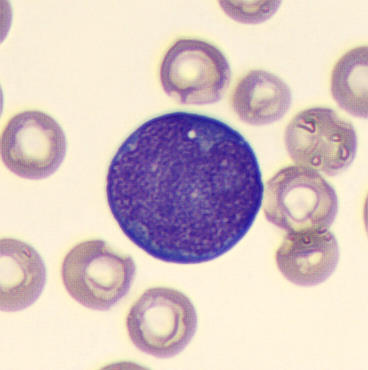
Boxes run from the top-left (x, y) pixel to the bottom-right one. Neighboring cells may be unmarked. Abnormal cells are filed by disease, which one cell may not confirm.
Peripheral blood smear.
(102, 109) to (267, 268): acute promyelocytic leukemia (AML-M3) cell